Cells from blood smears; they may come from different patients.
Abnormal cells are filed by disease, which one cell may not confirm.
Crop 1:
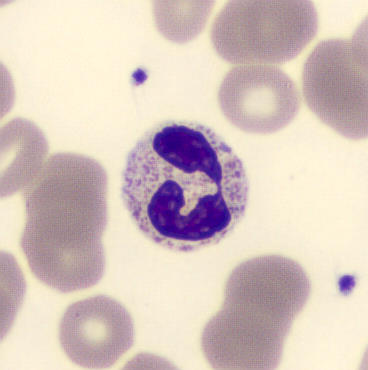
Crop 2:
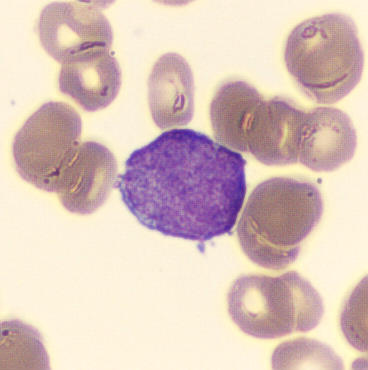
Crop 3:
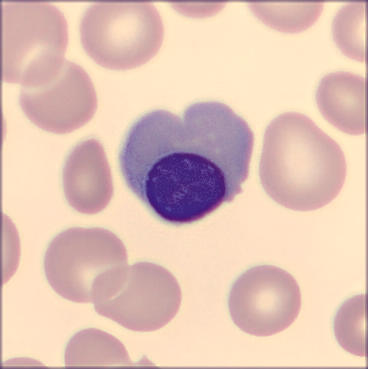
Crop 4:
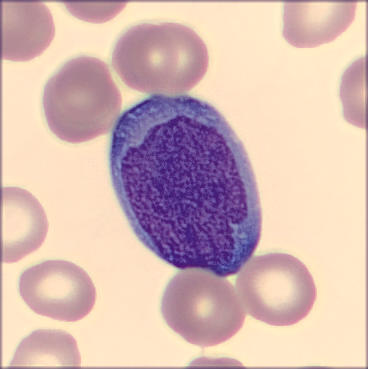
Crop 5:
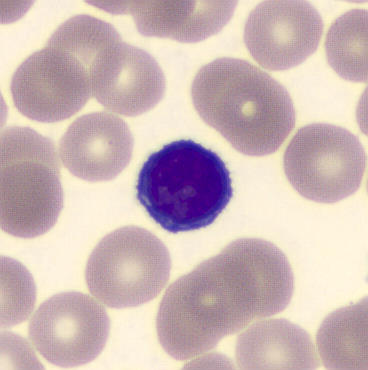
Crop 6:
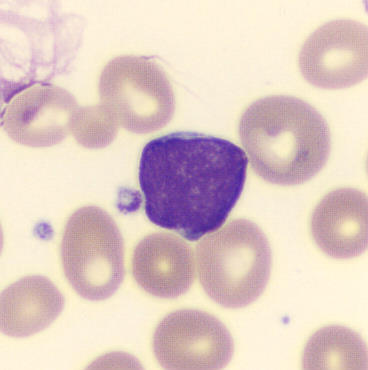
Crop 1: neutrophil
Crop 2: acute promyelocytic leukemia (AML-M3) cell
Crop 3: erythroblast
Crop 4: myeloblast
Crop 5: lymphocyte
Crop 6: mantle cell lymphoma cell